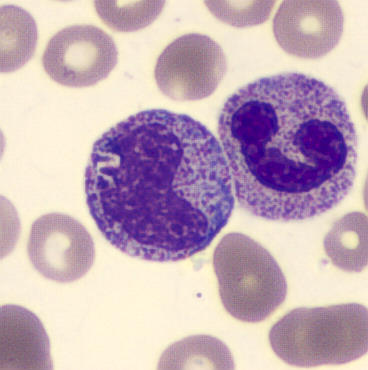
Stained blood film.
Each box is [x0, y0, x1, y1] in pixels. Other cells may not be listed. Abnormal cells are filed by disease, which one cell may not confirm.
Myelocyte: [82, 105, 235, 264]
Neutrophil: [215, 68, 361, 223]